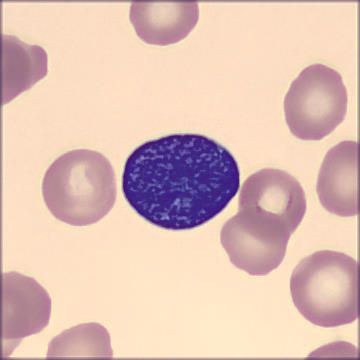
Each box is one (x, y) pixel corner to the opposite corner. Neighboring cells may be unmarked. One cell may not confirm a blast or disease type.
Peripheral blood smear.
Undifferentiated blast: (120, 131) to (240, 232)